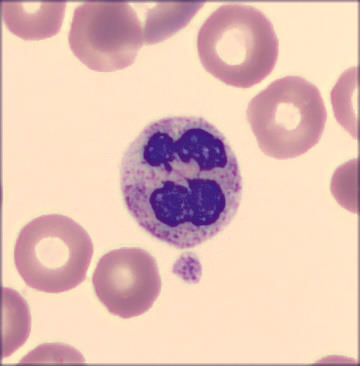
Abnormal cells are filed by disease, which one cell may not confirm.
Microscope photo of a blood film.
Neutrophil.